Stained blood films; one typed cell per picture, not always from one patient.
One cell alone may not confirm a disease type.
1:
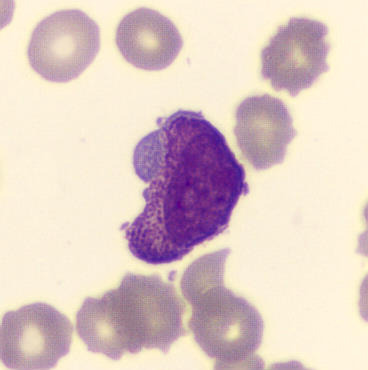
Acute promyelocytic leukemia (AML-M3) cell.
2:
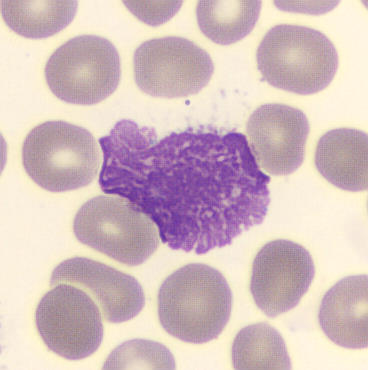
Lysed cell.
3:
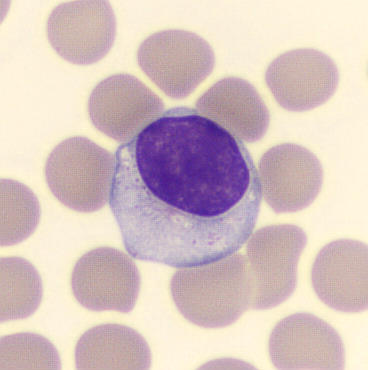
Hyperbasophilic/activated lymphocyte.
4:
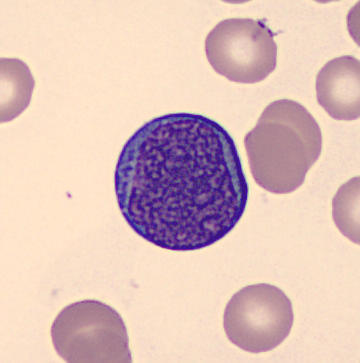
Myeloblast.
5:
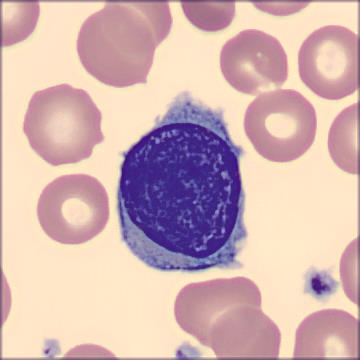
Sézary cell.
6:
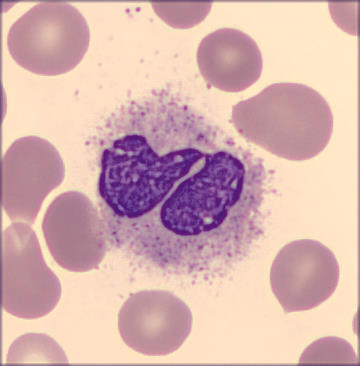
Lysed cell.